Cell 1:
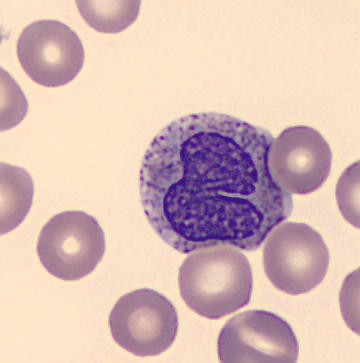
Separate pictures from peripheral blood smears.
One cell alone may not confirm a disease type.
Metamyelocyte.
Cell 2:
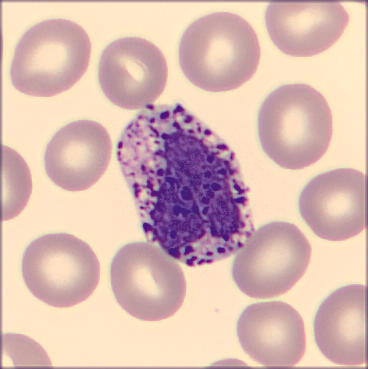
Basophil.
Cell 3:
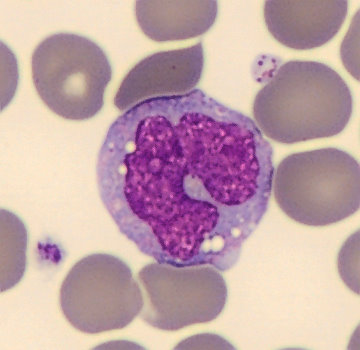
Monocyte.
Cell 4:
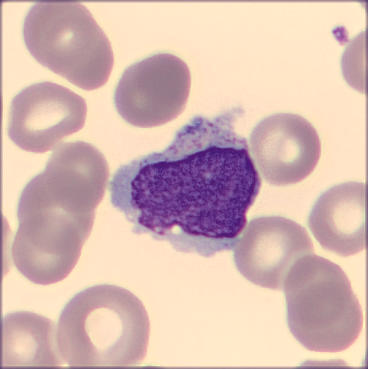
Large granular lymphocyte.
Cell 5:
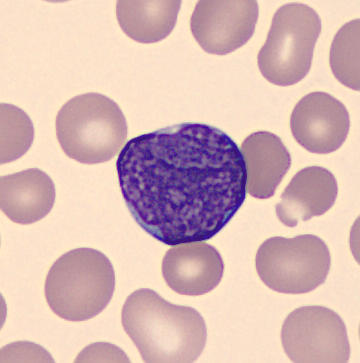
Lymphoblast.
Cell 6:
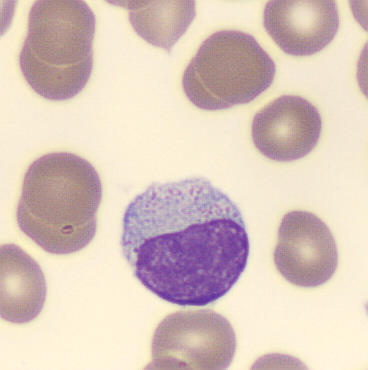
Large granular lymphocyte.
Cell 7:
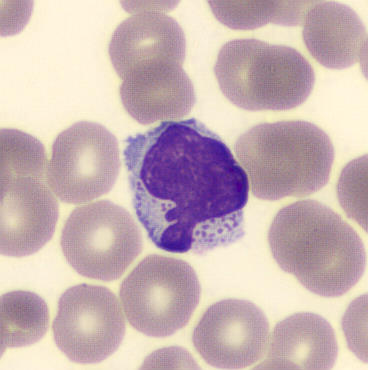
Large granular lymphocyte.
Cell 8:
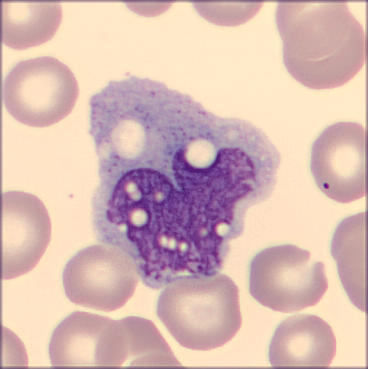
Monocyte.